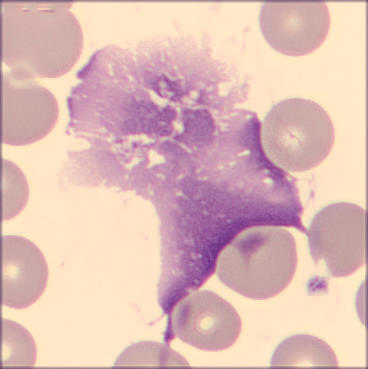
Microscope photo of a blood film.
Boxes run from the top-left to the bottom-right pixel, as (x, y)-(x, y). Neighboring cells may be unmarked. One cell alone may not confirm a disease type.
Lysed cell: (66, 28)-(300, 321)